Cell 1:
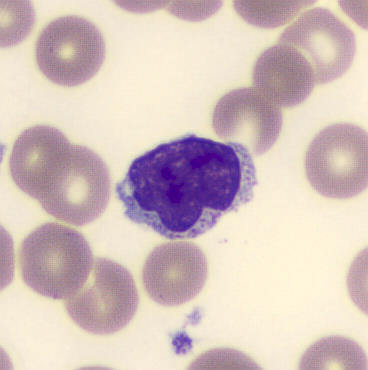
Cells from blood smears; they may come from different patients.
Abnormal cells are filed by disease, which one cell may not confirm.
Lymphocyte.
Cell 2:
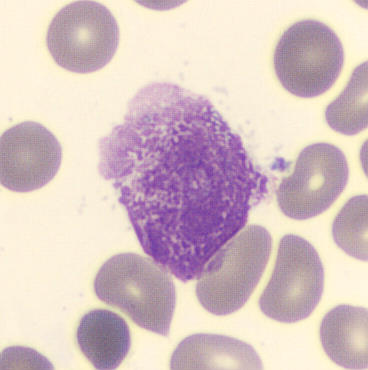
Lysed cell.
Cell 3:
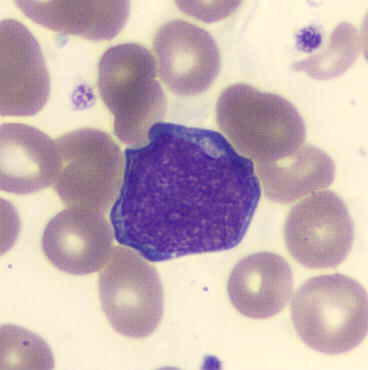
Myeloblast.